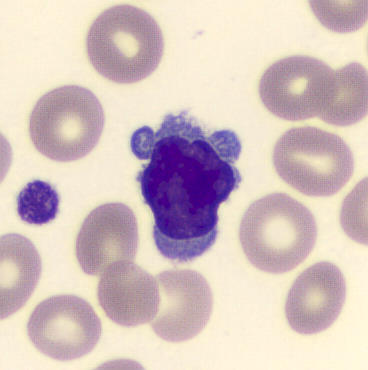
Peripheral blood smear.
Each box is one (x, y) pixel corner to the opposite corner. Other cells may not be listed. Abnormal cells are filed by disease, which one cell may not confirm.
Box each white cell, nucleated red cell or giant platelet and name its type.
Lymphocyte: (131, 108) to (244, 262)